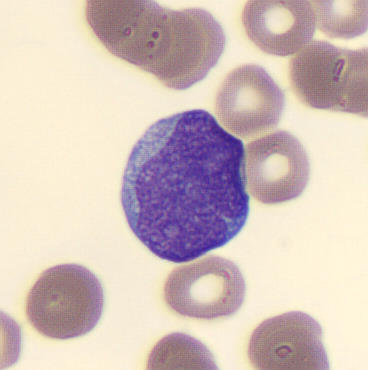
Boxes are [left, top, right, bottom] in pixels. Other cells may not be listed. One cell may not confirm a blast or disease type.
Stained blood film.
Undifferentiated blast: [116, 106, 255, 265]